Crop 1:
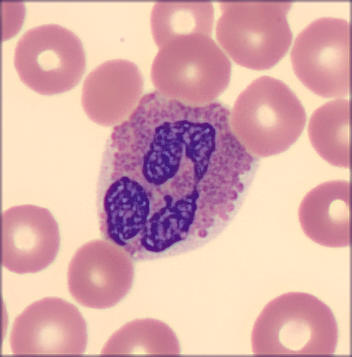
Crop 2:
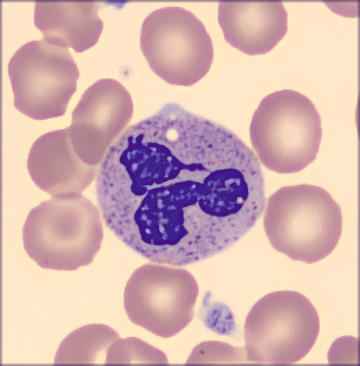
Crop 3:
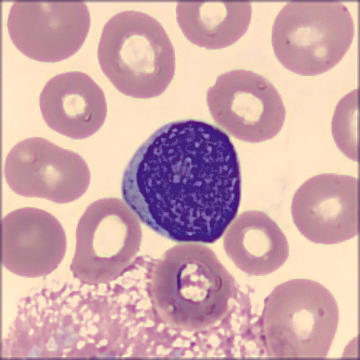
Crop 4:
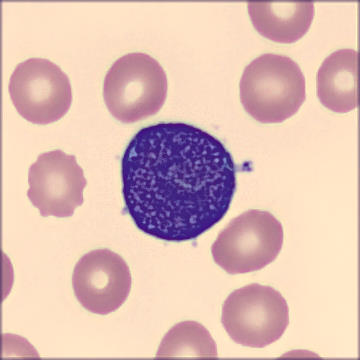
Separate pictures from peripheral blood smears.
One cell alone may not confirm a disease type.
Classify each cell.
Crop 1: eosinophil
Crop 2: neutrophil
Crop 3: undifferentiated blast
Crop 4: acute promyelocytic leukemia (AML-M3) cell